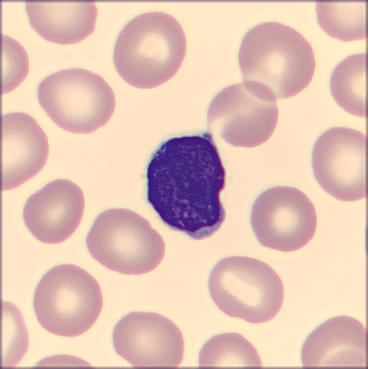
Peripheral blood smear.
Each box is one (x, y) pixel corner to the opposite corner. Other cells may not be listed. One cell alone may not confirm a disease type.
(143, 131) to (226, 239): Sézary cell